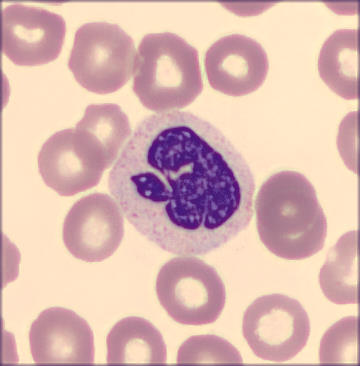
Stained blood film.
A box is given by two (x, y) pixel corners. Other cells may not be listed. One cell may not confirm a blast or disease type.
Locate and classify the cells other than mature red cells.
Neutrophil: (108, 108)-(255, 258)